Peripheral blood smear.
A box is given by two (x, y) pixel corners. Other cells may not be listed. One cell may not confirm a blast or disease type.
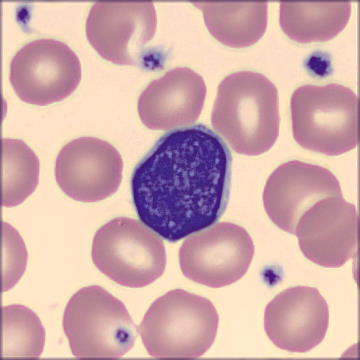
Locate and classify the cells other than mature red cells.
Chronic lymphocytic leukemia cell: (129, 122)-(233, 242)